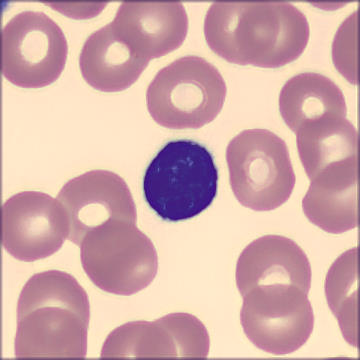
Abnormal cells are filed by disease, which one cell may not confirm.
Peripheral blood smear.
Chronic lymphocytic leukemia cell.